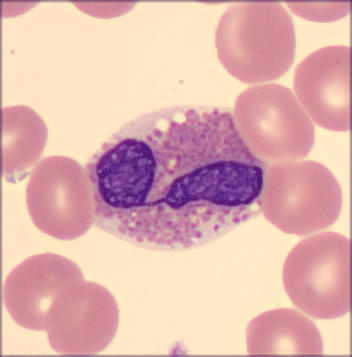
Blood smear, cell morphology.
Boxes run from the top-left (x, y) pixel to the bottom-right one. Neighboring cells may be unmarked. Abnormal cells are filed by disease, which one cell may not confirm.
(85, 100) to (263, 254): eosinophil